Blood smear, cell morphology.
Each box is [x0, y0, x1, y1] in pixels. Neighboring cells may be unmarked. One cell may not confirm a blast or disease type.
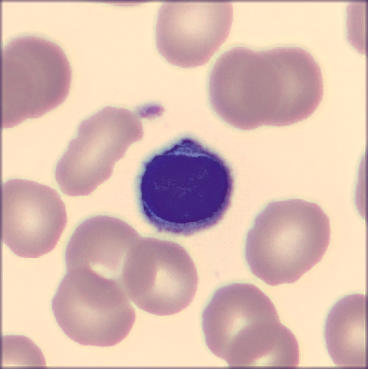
Lymphocyte: [134, 134, 234, 236]